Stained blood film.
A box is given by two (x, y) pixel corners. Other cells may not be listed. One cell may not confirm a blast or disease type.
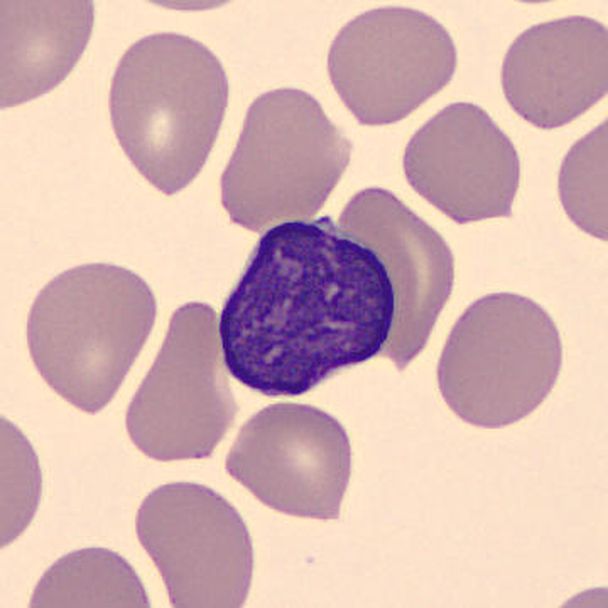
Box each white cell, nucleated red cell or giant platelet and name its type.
Chronic lymphocytic leukemia cell: (184, 205)-(404, 401)